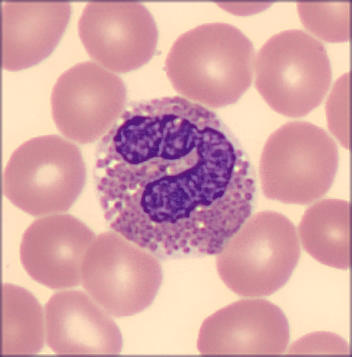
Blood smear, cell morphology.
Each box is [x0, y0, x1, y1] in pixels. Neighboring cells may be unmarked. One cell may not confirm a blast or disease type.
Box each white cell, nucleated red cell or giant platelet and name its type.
Eosinophil: [93, 94, 255, 262]